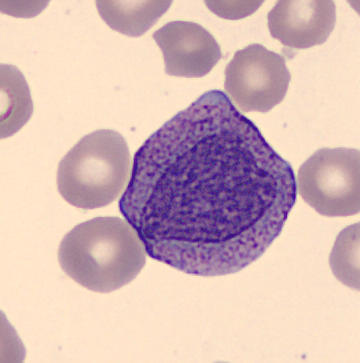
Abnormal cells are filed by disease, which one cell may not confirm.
Microscope photo of a blood film.
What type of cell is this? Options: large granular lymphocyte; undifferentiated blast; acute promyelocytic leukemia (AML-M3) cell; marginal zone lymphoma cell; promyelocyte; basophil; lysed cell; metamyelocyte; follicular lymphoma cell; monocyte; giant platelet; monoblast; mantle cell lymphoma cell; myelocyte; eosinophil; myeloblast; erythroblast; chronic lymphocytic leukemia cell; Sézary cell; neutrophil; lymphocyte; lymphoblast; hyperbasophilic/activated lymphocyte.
This is an acute promyelocytic leukemia (AML-M3) cell.